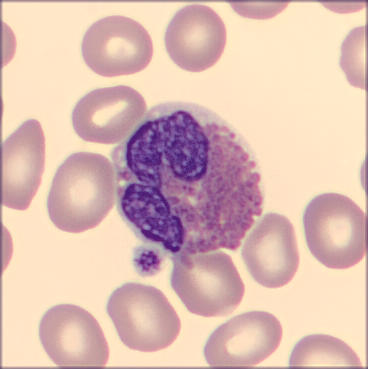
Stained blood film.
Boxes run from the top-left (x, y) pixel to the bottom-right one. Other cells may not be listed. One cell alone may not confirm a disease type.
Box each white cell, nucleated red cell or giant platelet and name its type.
Eosinophil: (110, 99) to (262, 258)